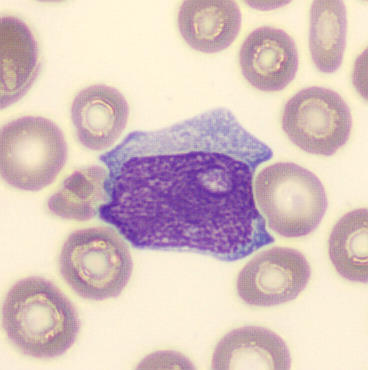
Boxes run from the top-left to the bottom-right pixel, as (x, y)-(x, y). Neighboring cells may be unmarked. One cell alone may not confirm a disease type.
Microscope photo of a blood film.
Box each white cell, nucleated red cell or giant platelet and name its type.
Undifferentiated blast: (95, 103)-(278, 264)